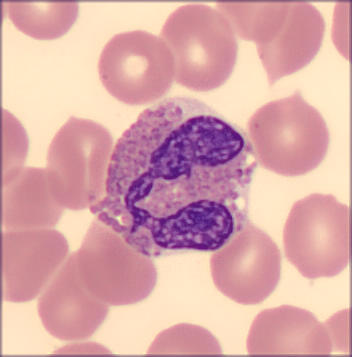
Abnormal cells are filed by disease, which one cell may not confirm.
Microscope photo of a blood film.
Eosinophil.